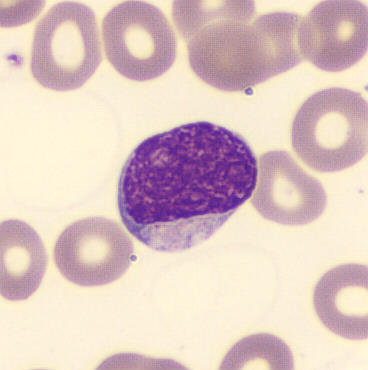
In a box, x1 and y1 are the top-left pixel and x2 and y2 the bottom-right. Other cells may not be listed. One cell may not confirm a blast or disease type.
Blood smear, cell morphology.
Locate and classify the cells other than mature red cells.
Myeloblast: x1=115 y1=118 x2=260 y2=255